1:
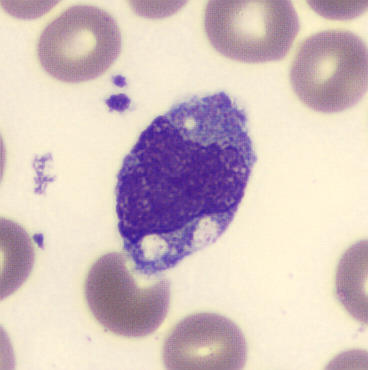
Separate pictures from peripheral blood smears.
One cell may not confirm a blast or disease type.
Monocyte.
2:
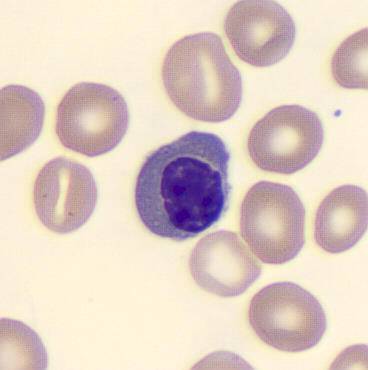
Erythroblast.